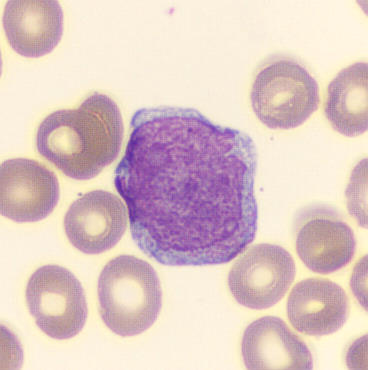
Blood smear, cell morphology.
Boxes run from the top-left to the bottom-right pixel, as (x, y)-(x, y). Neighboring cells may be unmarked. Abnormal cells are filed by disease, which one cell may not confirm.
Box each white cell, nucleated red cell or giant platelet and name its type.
Acute promyelocytic leukemia (AML-M3) cell: (114, 104)-(261, 271)